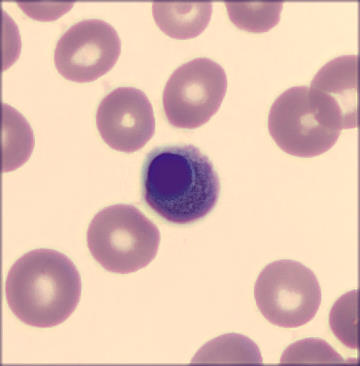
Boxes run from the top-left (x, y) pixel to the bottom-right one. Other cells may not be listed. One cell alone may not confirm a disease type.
Stained blood film.
(141, 141) to (219, 223): erythroblast